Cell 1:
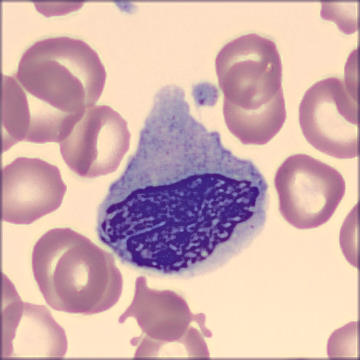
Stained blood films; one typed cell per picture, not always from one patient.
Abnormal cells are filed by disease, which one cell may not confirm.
Monocyte.
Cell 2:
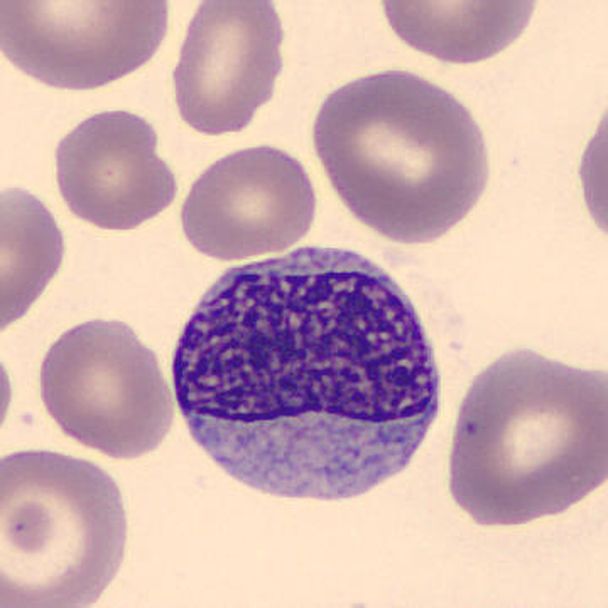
Myelocyte.
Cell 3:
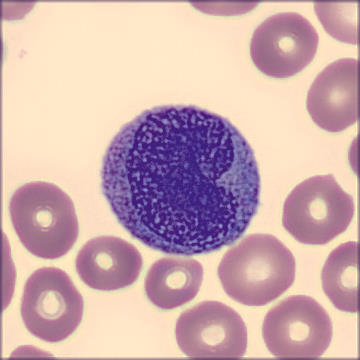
Acute promyelocytic leukemia (AML-M3) cell.
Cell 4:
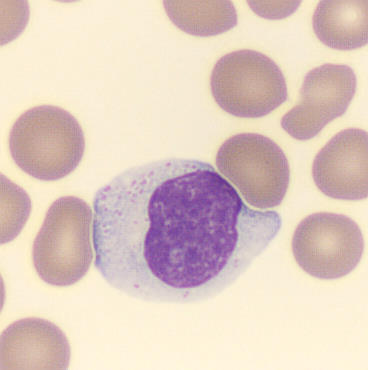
Large granular lymphocyte.
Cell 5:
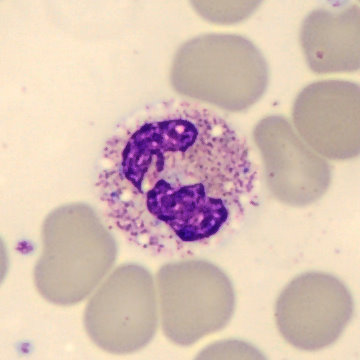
Neutrophil.
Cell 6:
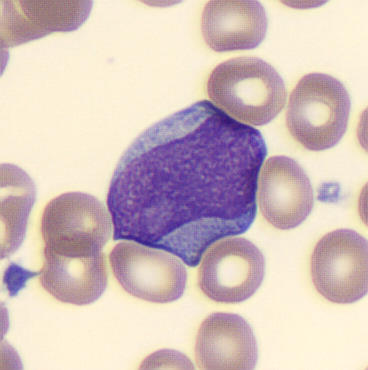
Myeloblast.